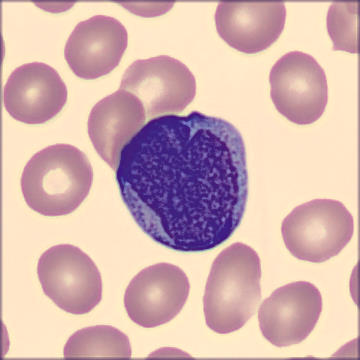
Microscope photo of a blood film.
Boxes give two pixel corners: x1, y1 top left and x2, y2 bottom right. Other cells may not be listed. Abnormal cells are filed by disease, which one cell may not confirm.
Acute promyelocytic leukemia (AML-M3) cell: x1=114 y1=108 x2=252 y2=254